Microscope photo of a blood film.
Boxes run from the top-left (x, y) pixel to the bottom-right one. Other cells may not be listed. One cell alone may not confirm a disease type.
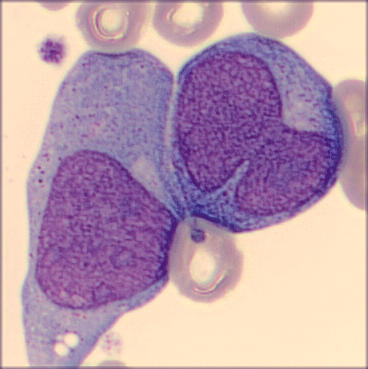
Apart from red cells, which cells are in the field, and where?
Monoblast: (24, 53) to (184, 355)
Monoblast: (164, 33) to (350, 230)